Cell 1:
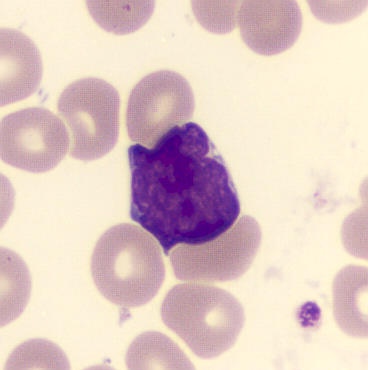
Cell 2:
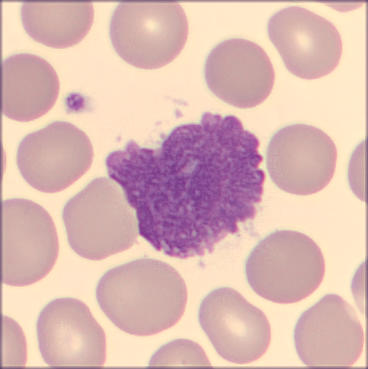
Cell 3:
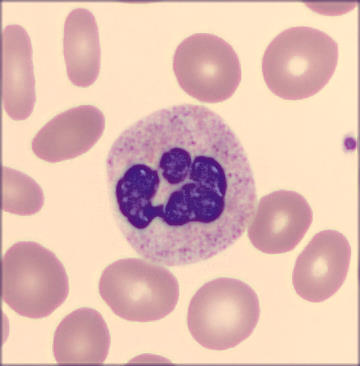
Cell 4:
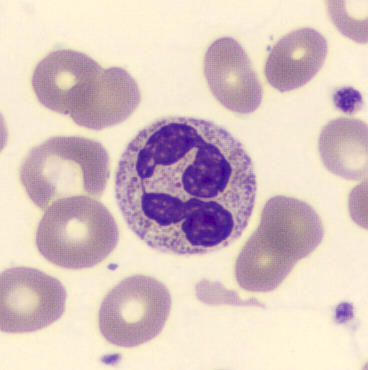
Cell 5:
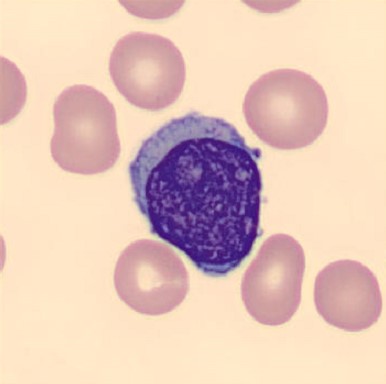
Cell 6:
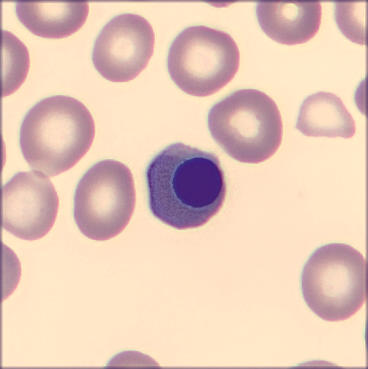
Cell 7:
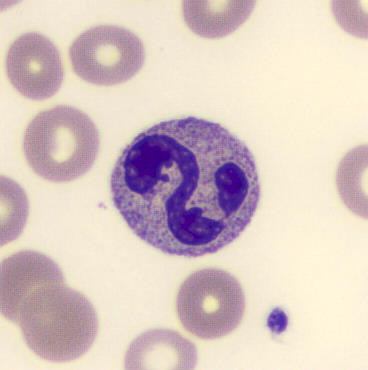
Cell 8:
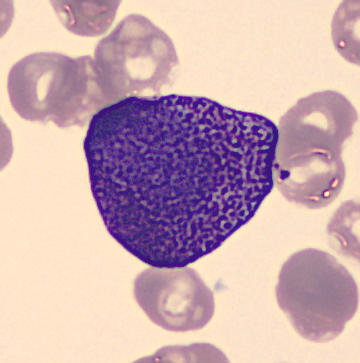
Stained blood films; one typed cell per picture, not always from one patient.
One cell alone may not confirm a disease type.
Cell 1: follicular lymphoma cell
Cell 2: lysed cell
Cell 3: neutrophil
Cell 4: neutrophil
Cell 5: mantle cell lymphoma cell
Cell 6: erythroblast
Cell 7: neutrophil
Cell 8: acute promyelocytic leukemia (AML-M3) cell